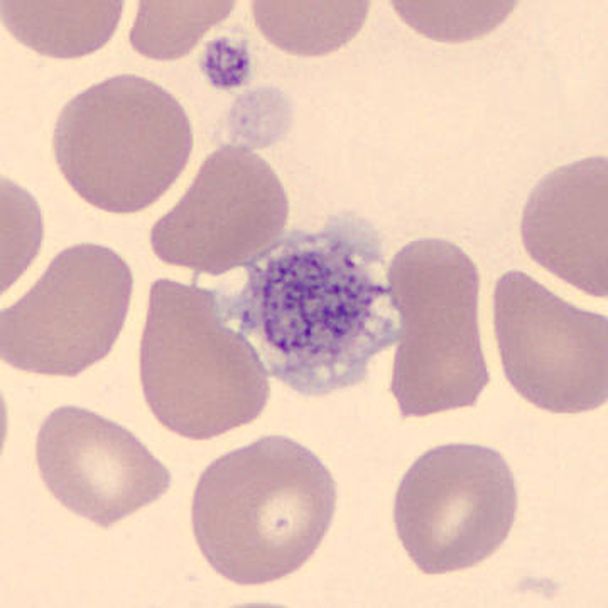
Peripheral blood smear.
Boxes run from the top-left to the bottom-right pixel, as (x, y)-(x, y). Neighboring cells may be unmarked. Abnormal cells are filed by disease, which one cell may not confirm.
Giant platelet: (239, 214)-(394, 399)